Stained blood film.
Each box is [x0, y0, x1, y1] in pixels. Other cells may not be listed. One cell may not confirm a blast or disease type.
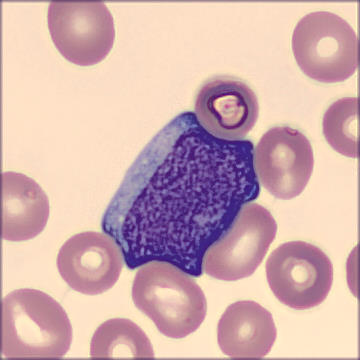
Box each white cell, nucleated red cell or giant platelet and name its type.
Undifferentiated blast: [102, 92, 260, 280]